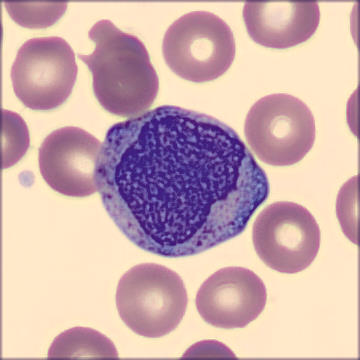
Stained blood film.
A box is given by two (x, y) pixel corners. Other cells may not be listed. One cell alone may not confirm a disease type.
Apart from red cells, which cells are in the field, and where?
Acute promyelocytic leukemia (AML-M3) cell: (92, 103)-(270, 259)